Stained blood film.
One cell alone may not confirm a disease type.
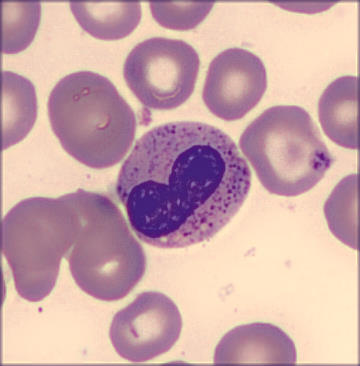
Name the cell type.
Metamyelocyte.